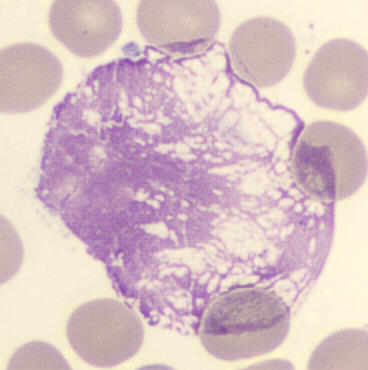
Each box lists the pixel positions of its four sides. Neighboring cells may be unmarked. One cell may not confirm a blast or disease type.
Peripheral blood smear.
Lysed cell: left=39, top=35, right=331, bottom=348